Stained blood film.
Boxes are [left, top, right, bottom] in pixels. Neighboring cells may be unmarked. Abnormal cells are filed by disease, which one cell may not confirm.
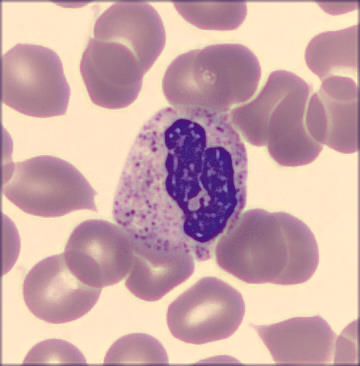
[111, 104, 249, 262]: neutrophil